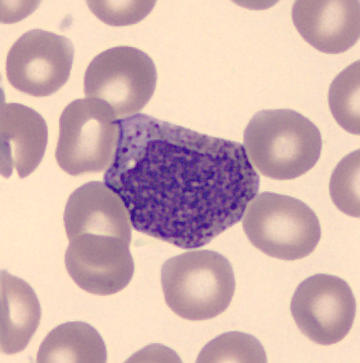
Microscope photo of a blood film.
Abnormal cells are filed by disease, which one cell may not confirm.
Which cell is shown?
Myelocyte.